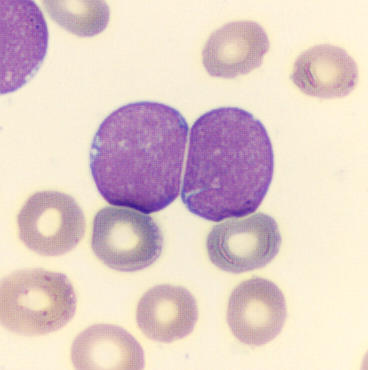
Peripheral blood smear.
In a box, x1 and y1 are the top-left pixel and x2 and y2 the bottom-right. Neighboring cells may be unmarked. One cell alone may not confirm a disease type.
x1=88 y1=99 x2=188 y2=213: lymphoblast
x1=181 y1=104 x2=276 y2=222: lymphoblast